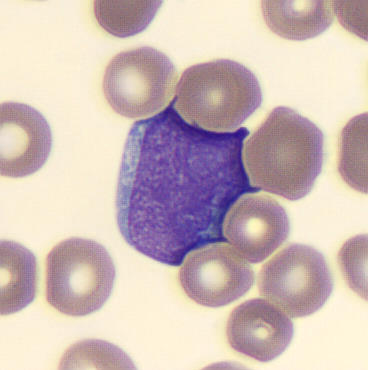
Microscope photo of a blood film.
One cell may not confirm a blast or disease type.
Classified as an undifferentiated blast.